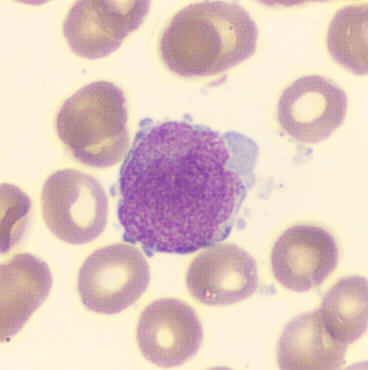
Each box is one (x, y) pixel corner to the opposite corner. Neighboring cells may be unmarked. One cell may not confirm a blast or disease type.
Peripheral blood smear.
Acute promyelocytic leukemia (AML-M3) cell: (111, 117) to (256, 259)